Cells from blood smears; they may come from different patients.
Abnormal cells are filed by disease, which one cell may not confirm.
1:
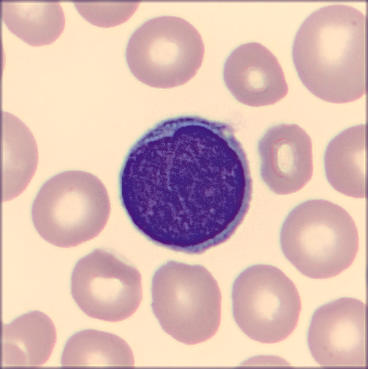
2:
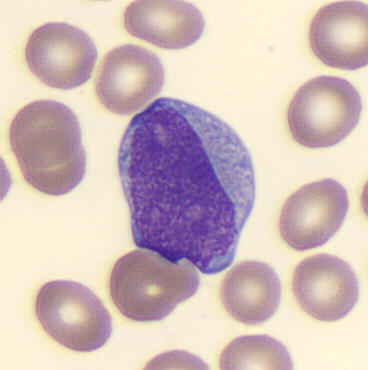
1: Sézary cell
2: myeloblast